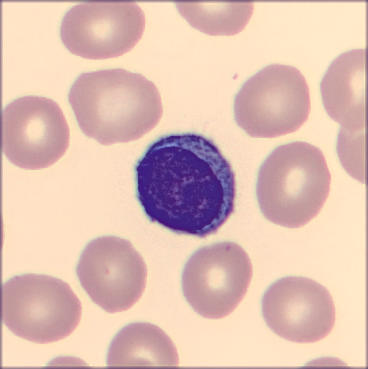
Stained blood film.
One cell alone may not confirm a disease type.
Cell type: lymphocyte.